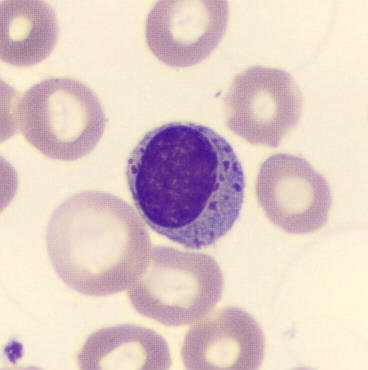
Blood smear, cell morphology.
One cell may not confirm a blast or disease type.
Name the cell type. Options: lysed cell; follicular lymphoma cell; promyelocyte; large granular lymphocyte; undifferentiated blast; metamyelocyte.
Large granular lymphocyte.